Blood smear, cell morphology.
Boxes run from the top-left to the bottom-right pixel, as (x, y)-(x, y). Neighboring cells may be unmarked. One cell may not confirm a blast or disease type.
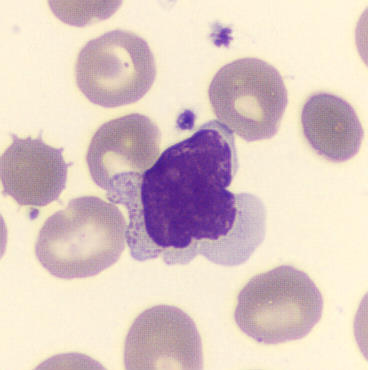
Large granular lymphocyte: (103, 121)-(226, 272)